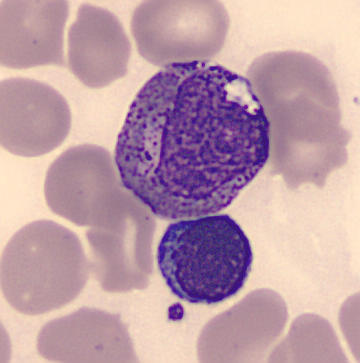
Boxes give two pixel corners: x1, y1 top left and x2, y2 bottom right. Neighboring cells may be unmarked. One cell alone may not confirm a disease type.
Stained blood film.
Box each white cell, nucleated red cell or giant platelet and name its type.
Promyelocyte: x1=113 y1=59 x2=269 y2=222
Lymphocyte: x1=144 y1=214 x2=243 y2=292